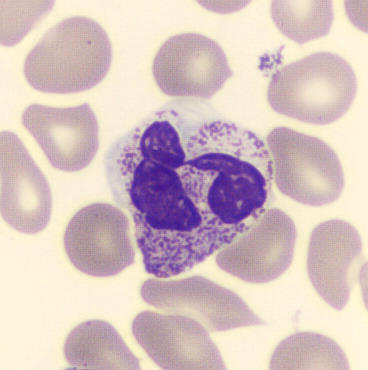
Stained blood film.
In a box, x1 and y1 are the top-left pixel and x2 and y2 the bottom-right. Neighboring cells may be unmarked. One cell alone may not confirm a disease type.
x1=102 y1=102 x2=271 y2=279: neutrophil